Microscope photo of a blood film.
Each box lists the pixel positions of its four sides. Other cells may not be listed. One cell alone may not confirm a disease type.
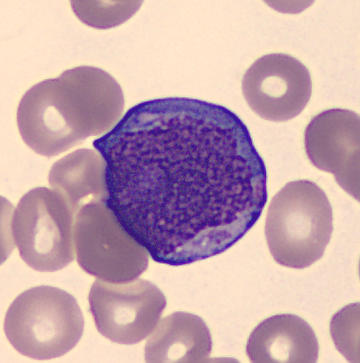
Lymphoblast: left=92, top=95, right=270, bottom=267